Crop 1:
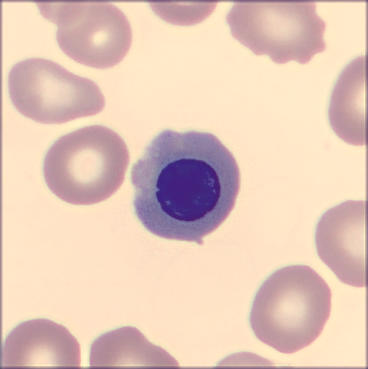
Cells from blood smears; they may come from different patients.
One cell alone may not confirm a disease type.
Erythroblast.
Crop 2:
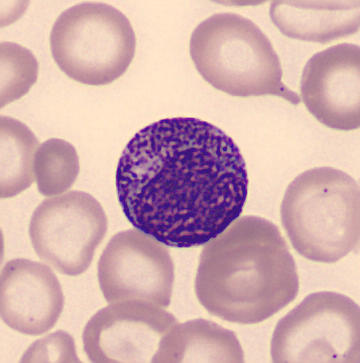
Myelocyte.